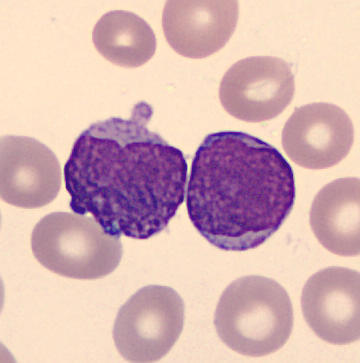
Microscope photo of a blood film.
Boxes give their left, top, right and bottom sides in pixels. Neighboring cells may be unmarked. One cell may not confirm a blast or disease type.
Lymphoblast: left=61, top=115, right=187, bottom=240
Lymphoblast: left=184, top=129, right=295, bottom=254